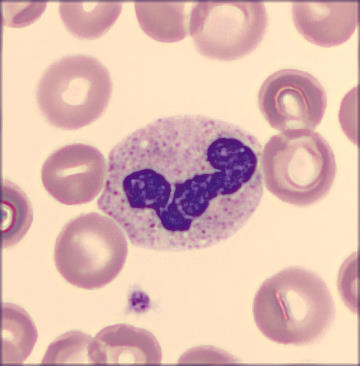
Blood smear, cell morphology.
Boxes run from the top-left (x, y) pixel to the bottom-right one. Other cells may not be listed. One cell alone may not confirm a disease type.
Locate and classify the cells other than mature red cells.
Neutrophil: (97, 112) to (266, 255)